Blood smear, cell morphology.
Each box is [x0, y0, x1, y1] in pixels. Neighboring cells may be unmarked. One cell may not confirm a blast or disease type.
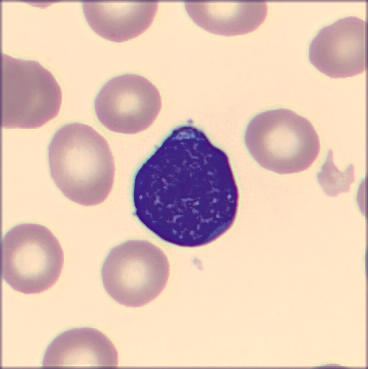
Lymphoblast: [128, 121, 240, 249]